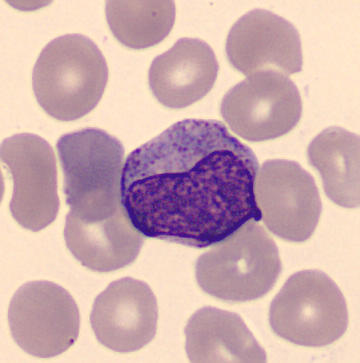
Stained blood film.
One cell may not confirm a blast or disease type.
Metamyelocyte.